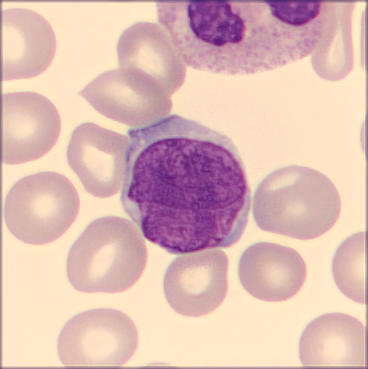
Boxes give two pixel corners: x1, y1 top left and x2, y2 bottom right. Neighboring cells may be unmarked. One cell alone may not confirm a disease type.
Peripheral blood smear.
Sézary cell: x1=119 y1=115 x2=251 y2=256